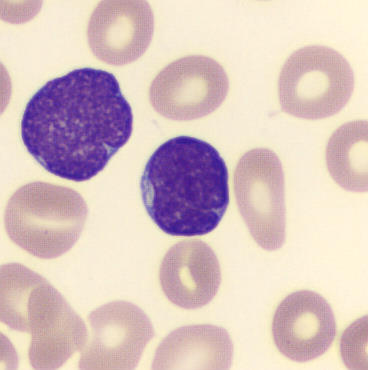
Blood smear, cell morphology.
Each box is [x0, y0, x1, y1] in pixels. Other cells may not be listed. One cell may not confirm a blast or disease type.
Mantle cell lymphoma cell: [18, 63, 136, 182]
Mantle cell lymphoma cell: [137, 133, 232, 238]